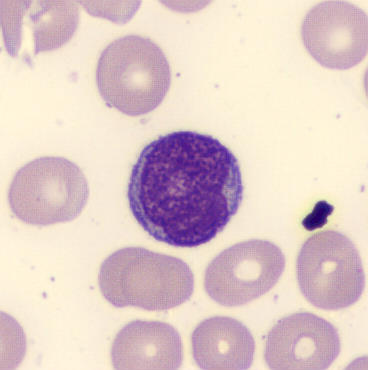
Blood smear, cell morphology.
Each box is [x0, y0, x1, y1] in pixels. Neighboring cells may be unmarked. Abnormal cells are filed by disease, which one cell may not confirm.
[125, 127, 245, 250]: lymphoblast